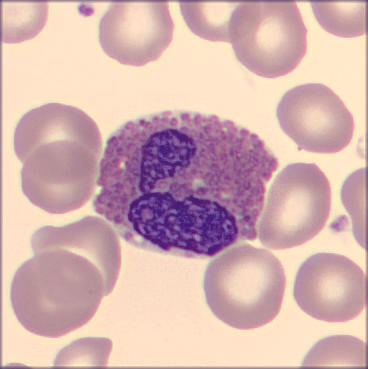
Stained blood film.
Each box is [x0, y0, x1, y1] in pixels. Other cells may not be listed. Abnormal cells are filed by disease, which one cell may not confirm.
Eosinophil: [93, 104, 274, 260]